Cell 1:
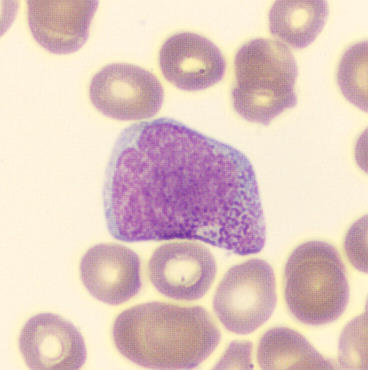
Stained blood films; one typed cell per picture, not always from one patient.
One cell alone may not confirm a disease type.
Acute promyelocytic leukemia (AML-M3) cell.
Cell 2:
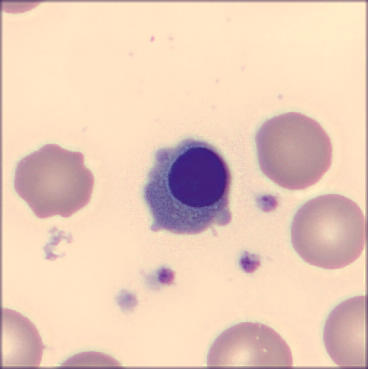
Erythroblast.
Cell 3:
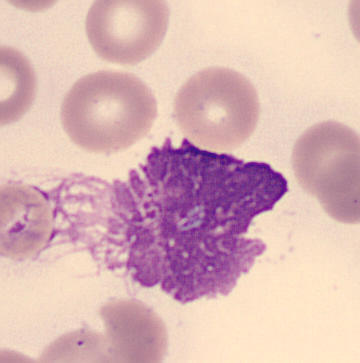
Lysed cell.